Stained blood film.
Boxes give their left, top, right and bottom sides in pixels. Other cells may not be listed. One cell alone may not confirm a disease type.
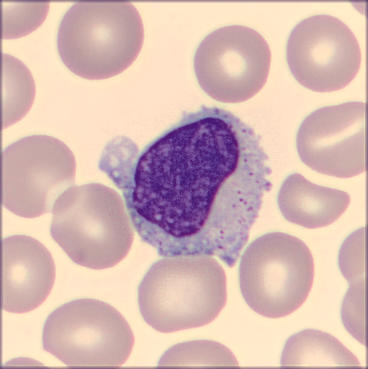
left=123, top=105, right=269, bottom=267: large granular lymphocyte